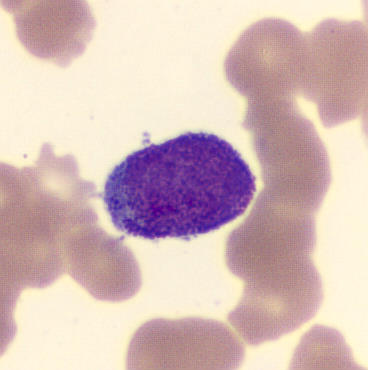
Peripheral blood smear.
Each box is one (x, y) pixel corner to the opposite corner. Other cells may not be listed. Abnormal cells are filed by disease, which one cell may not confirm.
Acute promyelocytic leukemia (AML-M3) cell: (99, 126) to (257, 243)